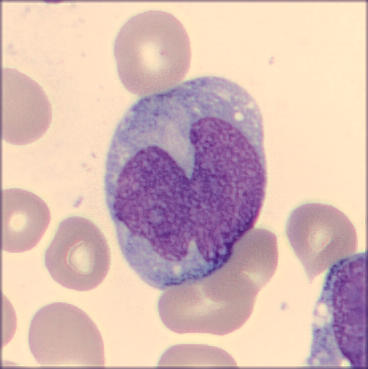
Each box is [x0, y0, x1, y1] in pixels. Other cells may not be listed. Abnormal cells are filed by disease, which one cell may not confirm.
Blood smear, cell morphology.
Monoblast: [101, 73, 271, 290]